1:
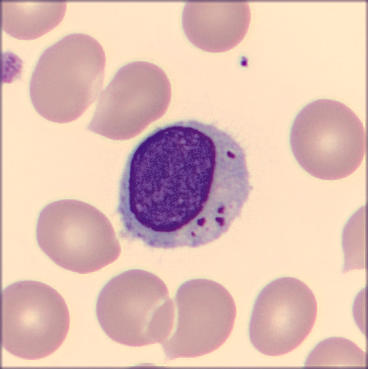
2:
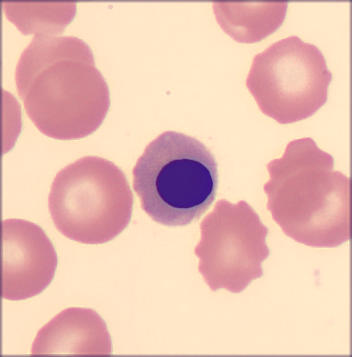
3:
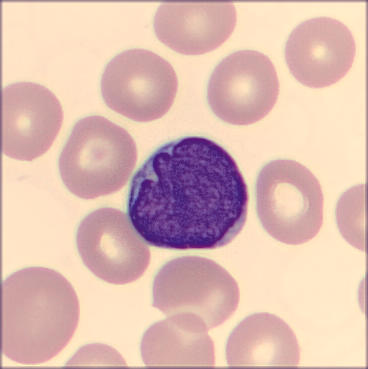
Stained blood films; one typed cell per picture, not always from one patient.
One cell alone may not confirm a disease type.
1: large granular lymphocyte
2: erythroblast
3: lymphoblast